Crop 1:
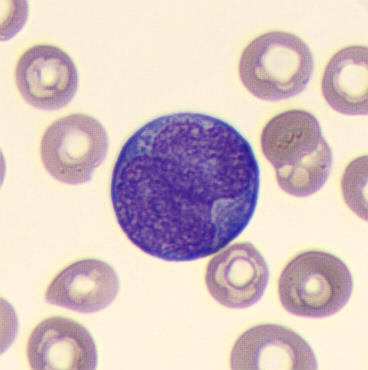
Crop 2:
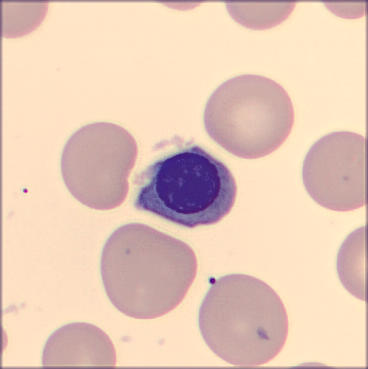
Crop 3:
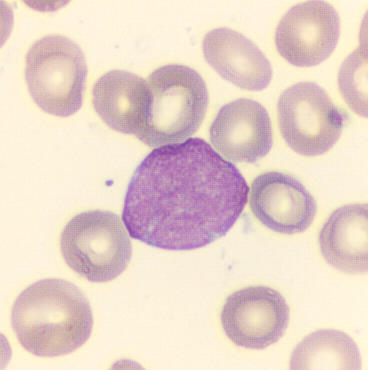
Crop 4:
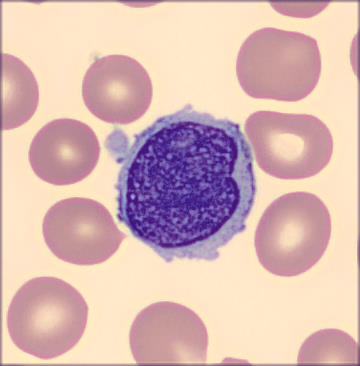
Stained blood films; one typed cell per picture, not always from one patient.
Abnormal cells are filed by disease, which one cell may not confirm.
Crop 1: acute promyelocytic leukemia (AML-M3) cell
Crop 2: erythroblast
Crop 3: lymphoblast
Crop 4: marginal zone lymphoma cell